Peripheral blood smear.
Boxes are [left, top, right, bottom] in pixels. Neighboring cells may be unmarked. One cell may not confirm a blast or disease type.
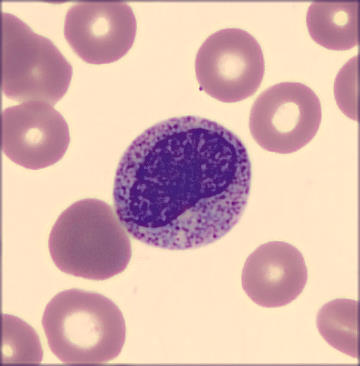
Metamyelocyte: [111, 113, 254, 253]